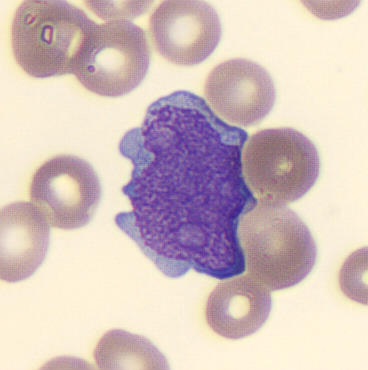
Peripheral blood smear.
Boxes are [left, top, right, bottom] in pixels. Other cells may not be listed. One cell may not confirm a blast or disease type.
[110, 85, 256, 283]: undifferentiated blast